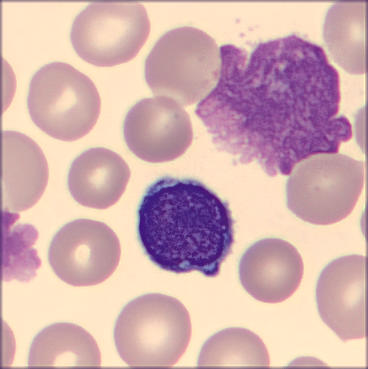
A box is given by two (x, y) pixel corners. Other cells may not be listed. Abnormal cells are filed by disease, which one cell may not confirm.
Stained blood film.
Chronic lymphocytic leukemia cell: (134, 173)-(235, 277)
Lysed cell: (192, 32)-(357, 160)